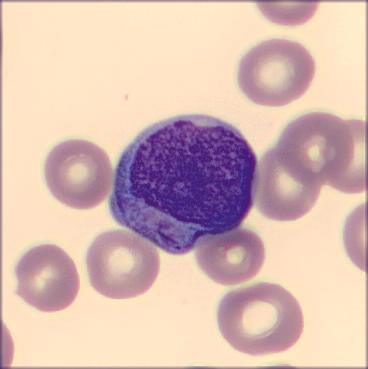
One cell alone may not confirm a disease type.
Blood smear, cell morphology.
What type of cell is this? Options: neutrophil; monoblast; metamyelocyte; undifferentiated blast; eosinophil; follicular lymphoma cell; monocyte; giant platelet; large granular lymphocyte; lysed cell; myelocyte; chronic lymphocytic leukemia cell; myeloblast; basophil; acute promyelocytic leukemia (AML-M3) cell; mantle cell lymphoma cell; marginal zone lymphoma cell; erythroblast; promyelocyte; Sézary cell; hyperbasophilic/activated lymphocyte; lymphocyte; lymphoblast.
This is a myeloblast.